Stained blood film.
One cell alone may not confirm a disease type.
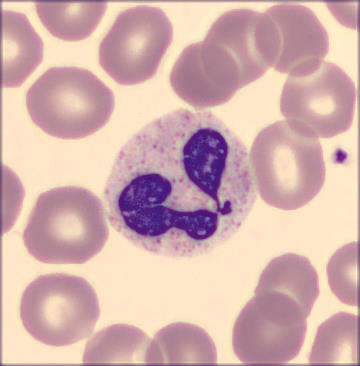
This is a neutrophil.